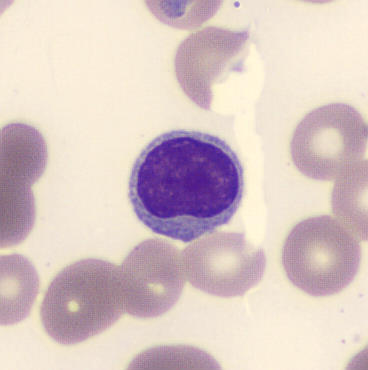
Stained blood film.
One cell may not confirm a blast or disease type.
The cell is a lymphocyte.